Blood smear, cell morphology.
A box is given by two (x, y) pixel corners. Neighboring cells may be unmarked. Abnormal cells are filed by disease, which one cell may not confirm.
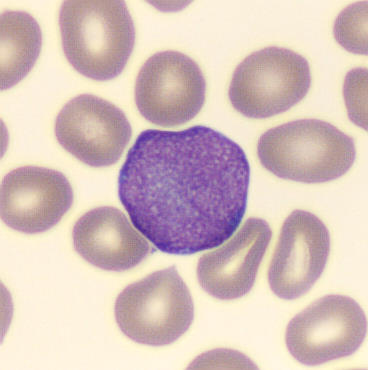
Undifferentiated blast: (115, 122)-(253, 258)